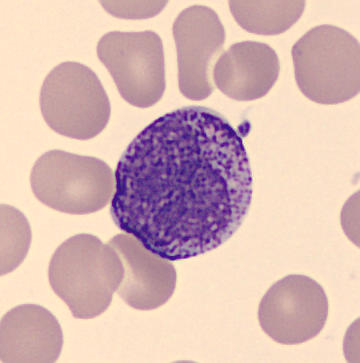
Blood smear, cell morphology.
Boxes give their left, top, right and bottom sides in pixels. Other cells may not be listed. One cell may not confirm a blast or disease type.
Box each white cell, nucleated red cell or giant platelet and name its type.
Basophil or promyelocyte (labeled differently on repeated readings): left=110, top=105, right=254, bottom=261